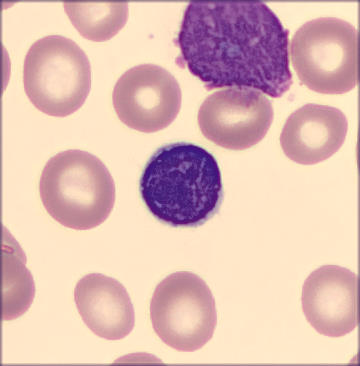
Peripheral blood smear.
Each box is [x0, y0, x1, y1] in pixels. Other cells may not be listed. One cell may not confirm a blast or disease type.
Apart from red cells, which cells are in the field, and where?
Chronic lymphocytic leukemia cell: [136, 140, 224, 228]
Chronic lymphocytic leukemia cell: [180, 0, 282, 90]